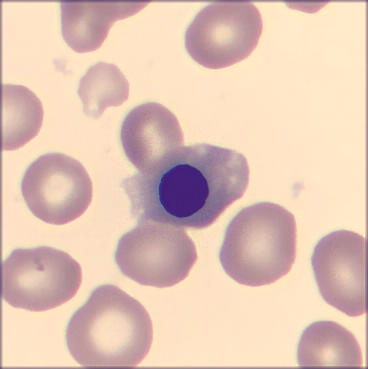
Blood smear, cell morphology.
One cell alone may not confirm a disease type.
Cell type: erythroblast.